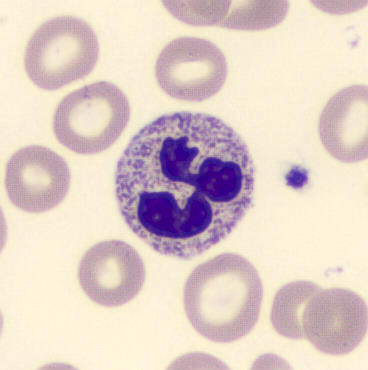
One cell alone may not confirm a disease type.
Blood smear, cell morphology.
Cell type: neutrophil.